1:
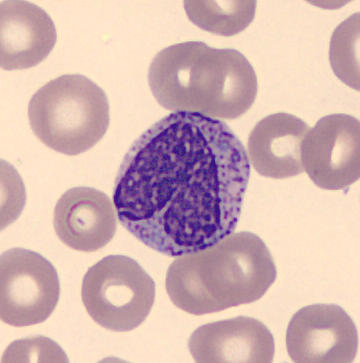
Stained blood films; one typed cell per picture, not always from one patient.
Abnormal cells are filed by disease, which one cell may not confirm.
Metamyelocyte.
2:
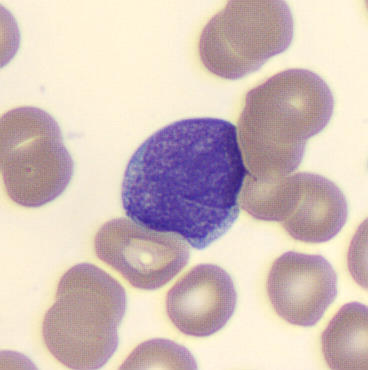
Myeloblast.